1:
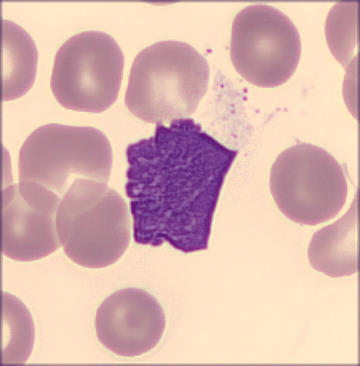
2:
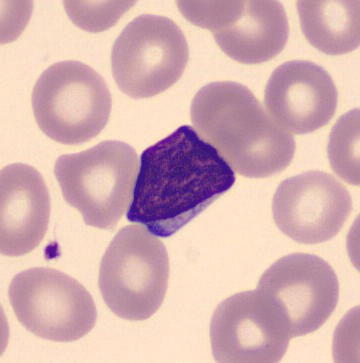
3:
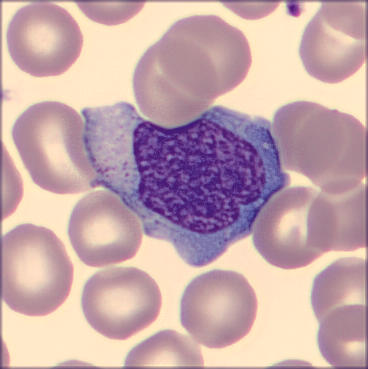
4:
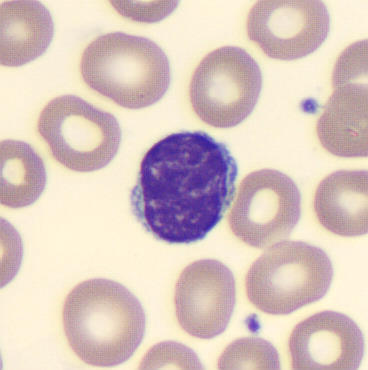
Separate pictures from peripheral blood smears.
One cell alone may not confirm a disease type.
1: lysed cell
2: chronic lymphocytic leukemia cell
3: hyperbasophilic/activated lymphocyte
4: chronic lymphocytic leukemia cell